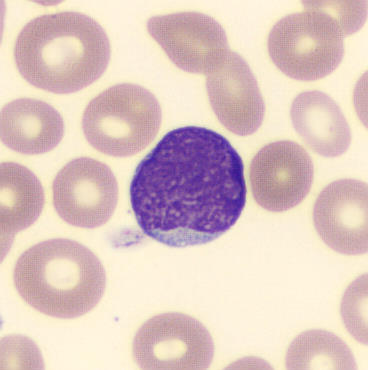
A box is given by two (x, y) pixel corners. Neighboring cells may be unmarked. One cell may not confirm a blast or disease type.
Peripheral blood smear.
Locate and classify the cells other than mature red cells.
Mantle cell lymphoma cell: (127, 123)-(248, 250)